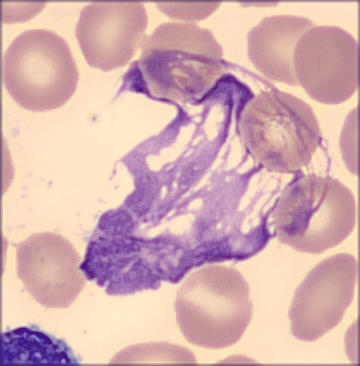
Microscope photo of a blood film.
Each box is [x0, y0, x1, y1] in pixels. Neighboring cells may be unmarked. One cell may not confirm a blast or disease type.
Lysed cell: [85, 38, 329, 298]